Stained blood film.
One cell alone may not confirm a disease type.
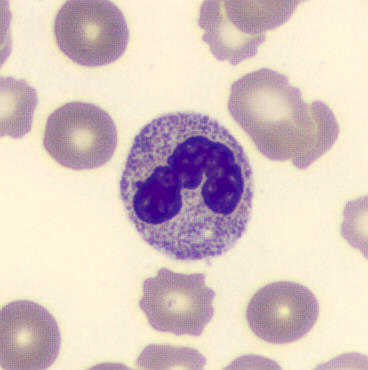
This is a neutrophil.